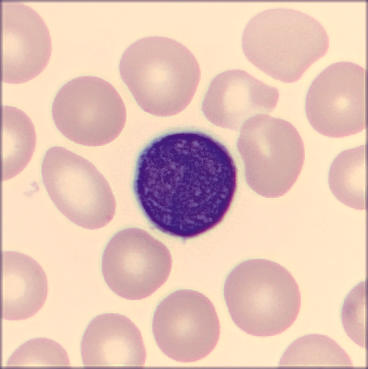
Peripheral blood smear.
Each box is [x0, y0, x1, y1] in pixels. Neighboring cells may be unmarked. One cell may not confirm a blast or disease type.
Sézary cell: [132, 126, 237, 239]